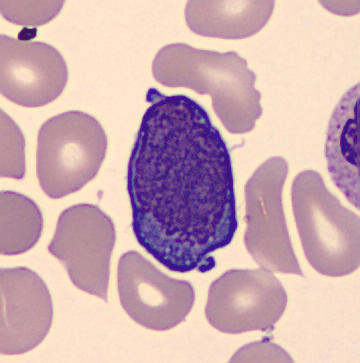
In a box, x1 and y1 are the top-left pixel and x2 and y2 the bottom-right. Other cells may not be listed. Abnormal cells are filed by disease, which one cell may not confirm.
Stained blood film.
x1=124 y1=89 x2=238 y2=277: myeloblast